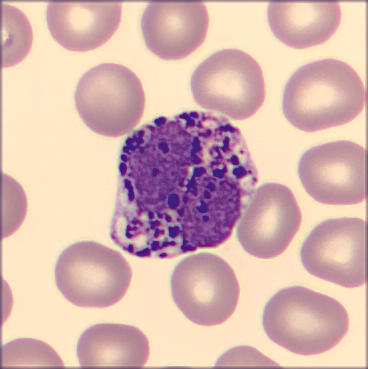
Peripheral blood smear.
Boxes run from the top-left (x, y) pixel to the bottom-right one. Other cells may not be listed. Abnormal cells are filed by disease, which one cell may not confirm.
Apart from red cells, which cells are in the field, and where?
Basophil: (107, 106) to (257, 259)